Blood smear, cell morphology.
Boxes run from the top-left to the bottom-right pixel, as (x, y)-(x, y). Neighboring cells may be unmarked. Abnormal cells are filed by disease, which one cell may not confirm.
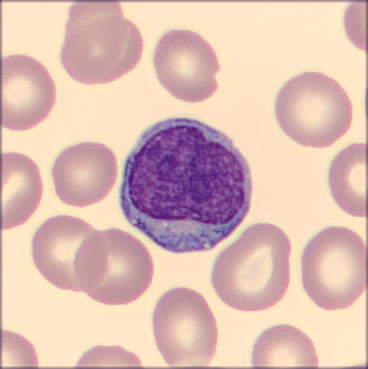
Hyperbasophilic/activated lymphocyte: (117, 116)-(254, 256)